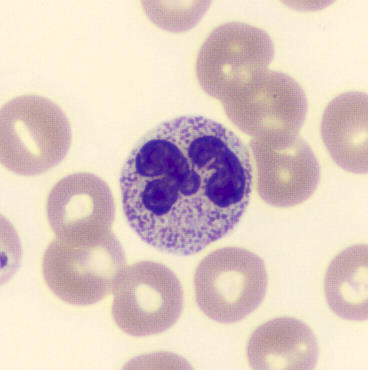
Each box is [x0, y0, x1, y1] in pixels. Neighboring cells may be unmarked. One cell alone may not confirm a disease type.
Stained blood film.
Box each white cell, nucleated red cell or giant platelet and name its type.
Neutrophil: [117, 112, 257, 259]